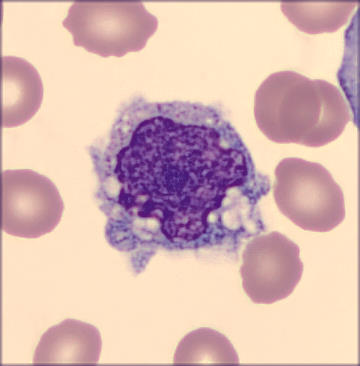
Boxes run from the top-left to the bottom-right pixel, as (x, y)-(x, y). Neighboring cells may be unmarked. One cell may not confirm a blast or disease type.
Microscope photo of a blood film.
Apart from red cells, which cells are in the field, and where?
Monocyte: (88, 94)-(269, 277)
Monocyte: (336, 3)-(357, 142)